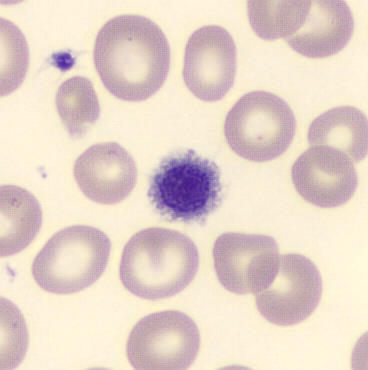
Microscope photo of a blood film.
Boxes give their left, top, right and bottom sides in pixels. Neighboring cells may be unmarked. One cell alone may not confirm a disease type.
Giant platelet: left=146, top=149, right=226, bottom=224